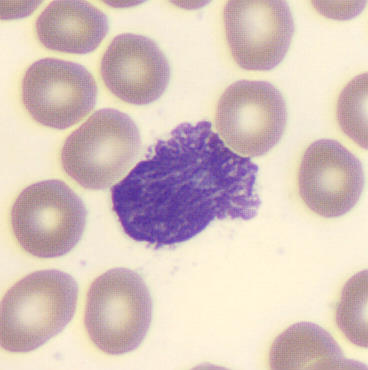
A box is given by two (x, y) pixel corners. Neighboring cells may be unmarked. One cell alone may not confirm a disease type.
Blood smear, cell morphology.
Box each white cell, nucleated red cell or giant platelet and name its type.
Lysed cell: (109, 118)-(265, 254)